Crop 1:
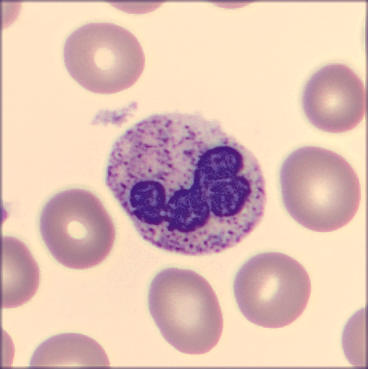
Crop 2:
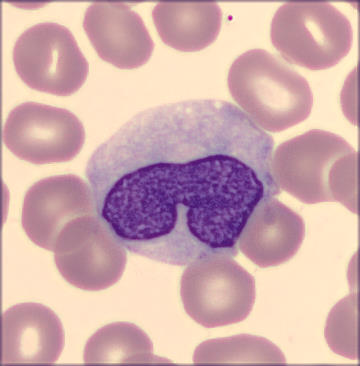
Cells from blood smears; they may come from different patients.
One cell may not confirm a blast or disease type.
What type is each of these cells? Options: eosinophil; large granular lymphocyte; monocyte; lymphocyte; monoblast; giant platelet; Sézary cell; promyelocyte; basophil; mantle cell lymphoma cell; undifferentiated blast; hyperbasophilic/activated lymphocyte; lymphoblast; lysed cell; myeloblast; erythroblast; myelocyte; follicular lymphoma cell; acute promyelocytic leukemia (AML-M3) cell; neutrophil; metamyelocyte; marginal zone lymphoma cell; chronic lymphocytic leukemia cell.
Crop 1: neutrophil
Crop 2: monocyte